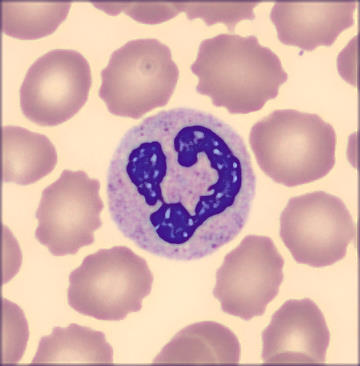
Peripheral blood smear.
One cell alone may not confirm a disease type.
The cell is a neutrophil.